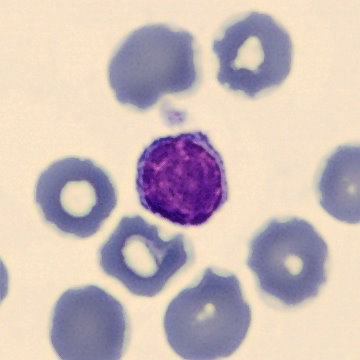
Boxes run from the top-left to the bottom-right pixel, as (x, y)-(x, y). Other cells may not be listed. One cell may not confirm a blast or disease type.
Microscope photo of a blood film.
Chronic lymphocytic leukemia cell: (133, 129)-(230, 226)